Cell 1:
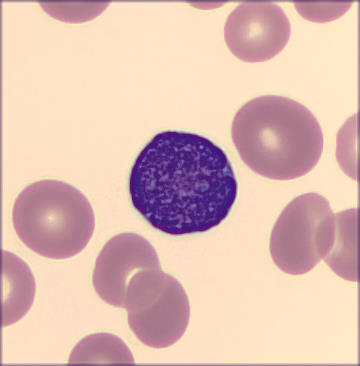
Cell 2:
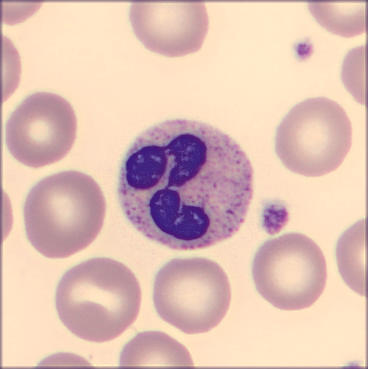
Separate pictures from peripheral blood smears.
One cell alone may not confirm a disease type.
Cell 1: lymphoblast
Cell 2: neutrophil